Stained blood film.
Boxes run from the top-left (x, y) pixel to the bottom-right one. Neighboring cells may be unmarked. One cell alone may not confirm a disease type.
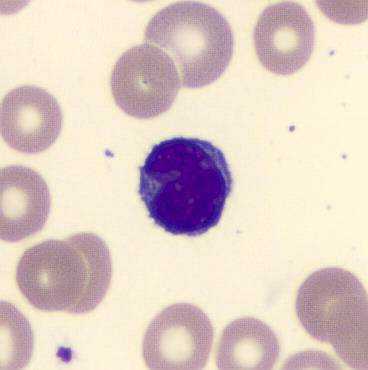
(136, 133) to (236, 239): lymphocyte